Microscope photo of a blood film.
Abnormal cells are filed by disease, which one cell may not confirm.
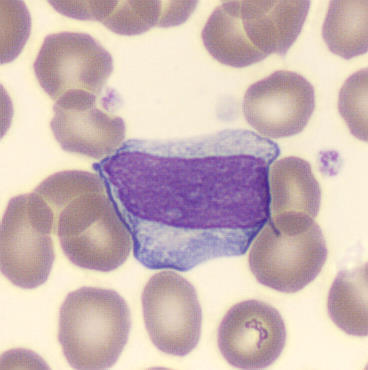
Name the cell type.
Hyperbasophilic/activated lymphocyte.